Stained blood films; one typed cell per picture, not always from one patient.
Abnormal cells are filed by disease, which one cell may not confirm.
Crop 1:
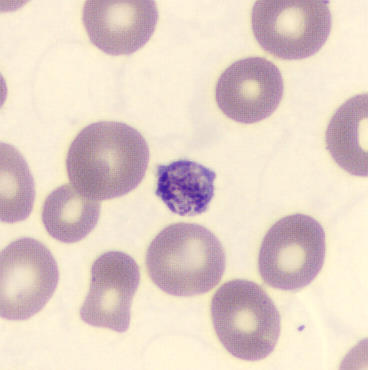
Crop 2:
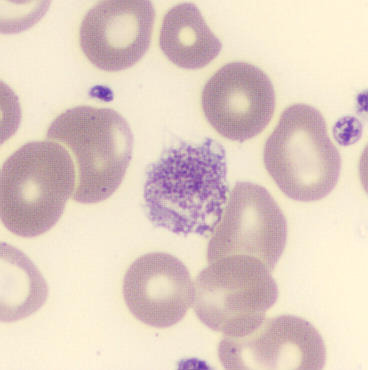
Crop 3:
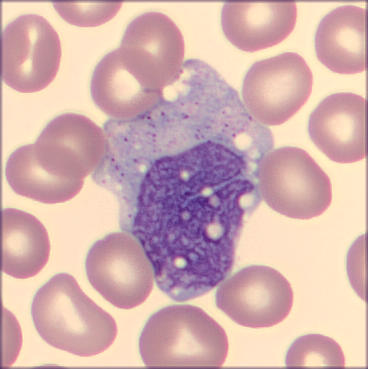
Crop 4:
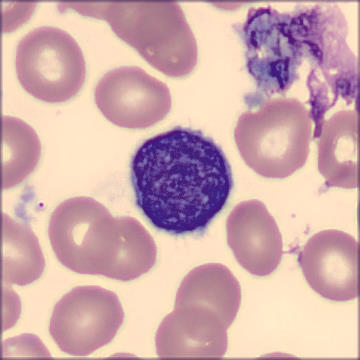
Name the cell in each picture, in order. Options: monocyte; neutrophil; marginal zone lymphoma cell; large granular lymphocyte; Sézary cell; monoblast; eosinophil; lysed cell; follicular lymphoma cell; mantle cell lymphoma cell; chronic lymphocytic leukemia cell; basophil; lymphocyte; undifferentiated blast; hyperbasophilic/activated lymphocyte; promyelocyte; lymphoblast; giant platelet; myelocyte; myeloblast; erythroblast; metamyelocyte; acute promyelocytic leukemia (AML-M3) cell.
Crop 1: giant platelet
Crop 2: giant platelet
Crop 3: monocyte
Crop 4: mantle cell lymphoma cell